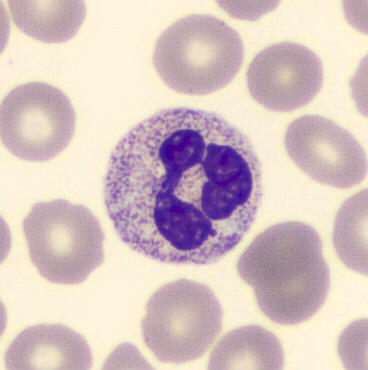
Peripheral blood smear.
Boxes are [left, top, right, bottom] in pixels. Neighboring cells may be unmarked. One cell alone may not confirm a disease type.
[100, 105, 263, 269]: neutrophil